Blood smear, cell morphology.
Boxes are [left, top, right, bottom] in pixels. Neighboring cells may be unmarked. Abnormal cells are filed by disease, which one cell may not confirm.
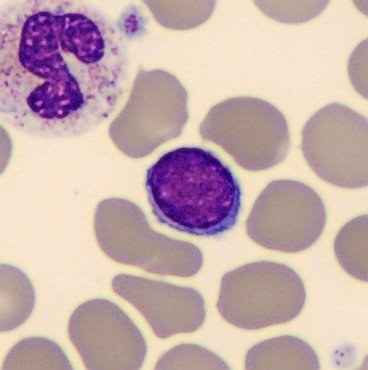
[144, 143, 243, 239]: lymphocyte